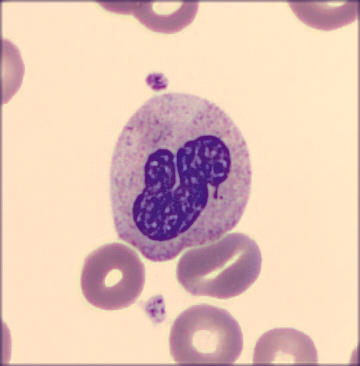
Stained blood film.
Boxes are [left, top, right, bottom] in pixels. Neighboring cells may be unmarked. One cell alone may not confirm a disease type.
[107, 90, 252, 264]: neutrophil